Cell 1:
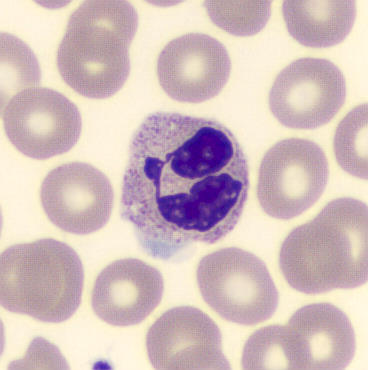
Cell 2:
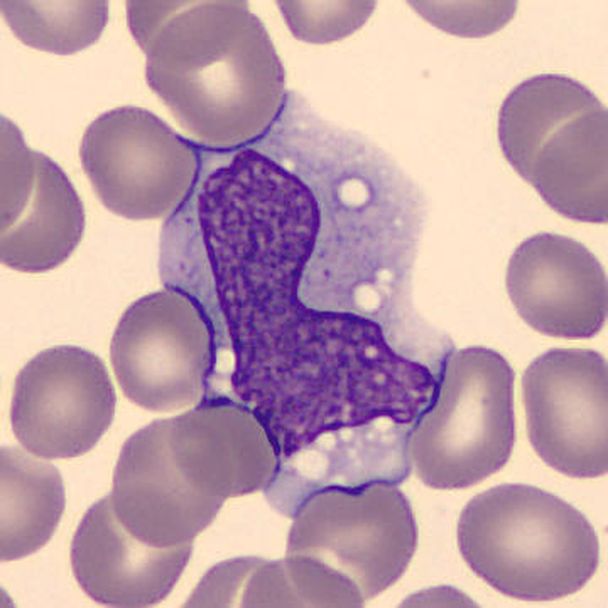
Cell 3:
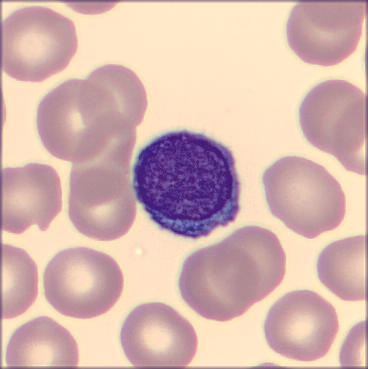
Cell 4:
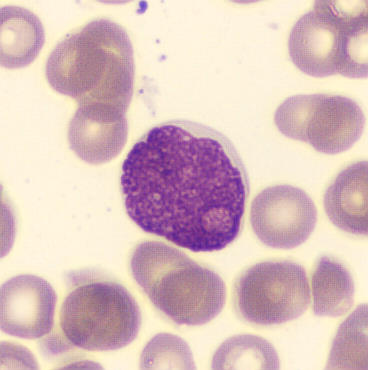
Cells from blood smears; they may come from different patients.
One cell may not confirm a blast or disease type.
Cell 1: neutrophil
Cell 2: monocyte
Cell 3: lymphocyte
Cell 4: lymphoblast